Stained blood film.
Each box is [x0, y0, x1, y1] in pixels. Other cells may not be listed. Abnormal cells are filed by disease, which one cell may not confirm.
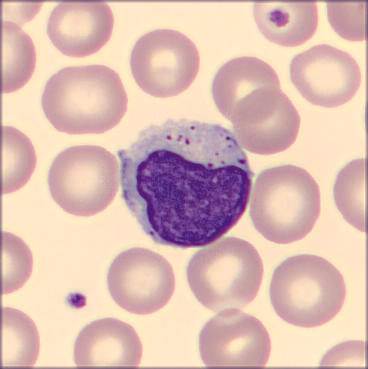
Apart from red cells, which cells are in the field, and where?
Large granular lymphocyte: [120, 117, 253, 250]